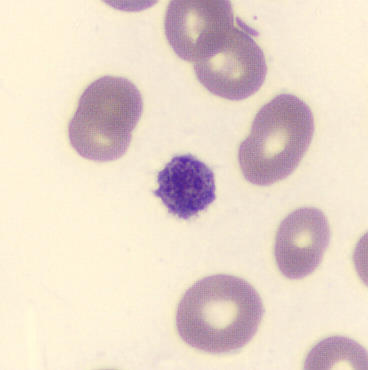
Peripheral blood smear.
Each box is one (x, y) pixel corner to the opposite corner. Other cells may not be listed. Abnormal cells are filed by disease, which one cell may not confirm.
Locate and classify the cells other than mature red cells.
Giant platelet: (148, 149) to (230, 228)